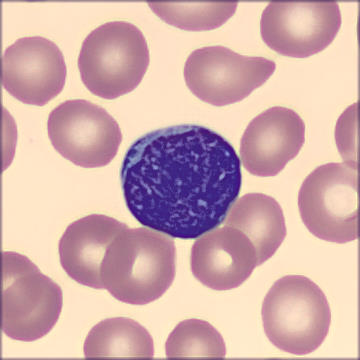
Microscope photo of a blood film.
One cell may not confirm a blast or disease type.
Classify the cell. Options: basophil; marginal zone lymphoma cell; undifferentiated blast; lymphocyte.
The cell is an undifferentiated blast.